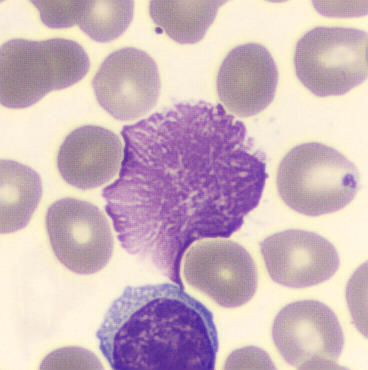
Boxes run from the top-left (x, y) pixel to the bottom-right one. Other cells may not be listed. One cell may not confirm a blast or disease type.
Microscope photo of a blood film.
Lysed cell: (102, 97) to (266, 283)